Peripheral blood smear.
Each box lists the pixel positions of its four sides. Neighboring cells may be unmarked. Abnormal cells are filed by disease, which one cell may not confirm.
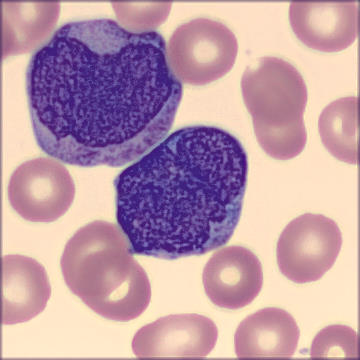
Acute promyelocytic leukemia (AML-M3) cell: left=23, top=15, right=183, bottom=168
Acute promyelocytic leukemia (AML-M3) cell: left=113, top=122, right=251, bottom=259